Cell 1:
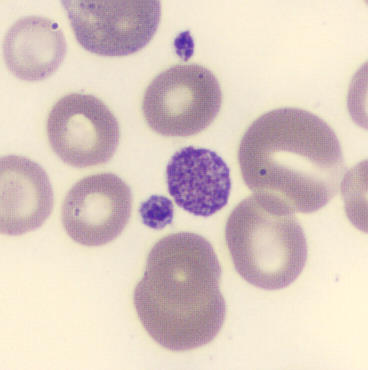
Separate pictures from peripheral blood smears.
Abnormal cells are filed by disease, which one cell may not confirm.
Giant platelet.
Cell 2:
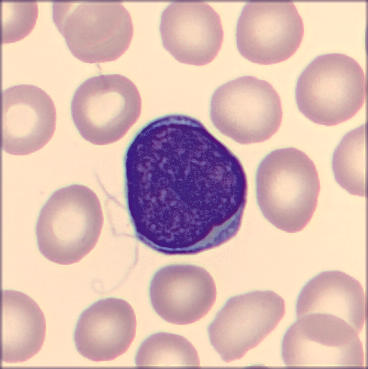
Lymphoblast.
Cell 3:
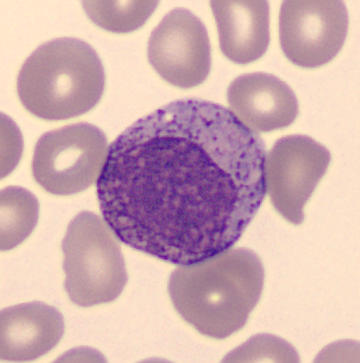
Large granular lymphocyte.
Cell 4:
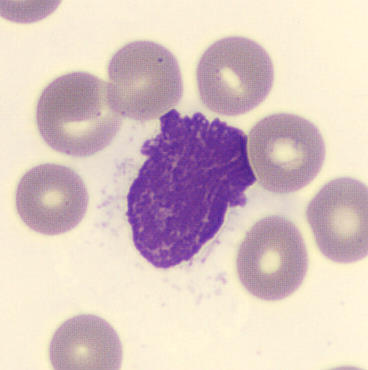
Lysed cell.
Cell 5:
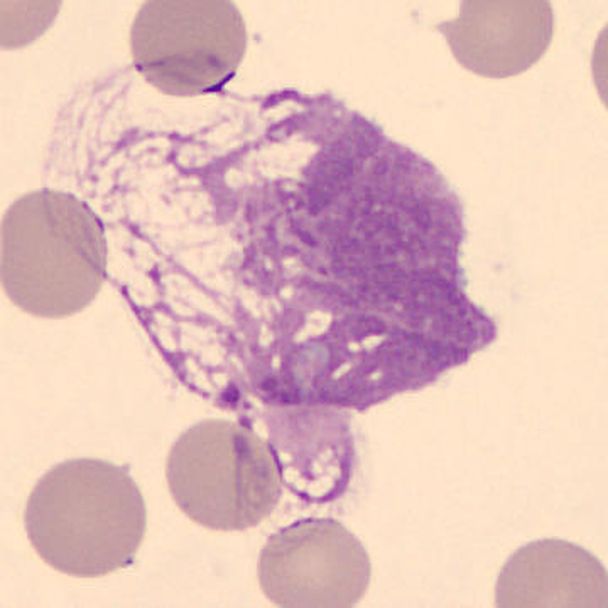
Lysed cell.
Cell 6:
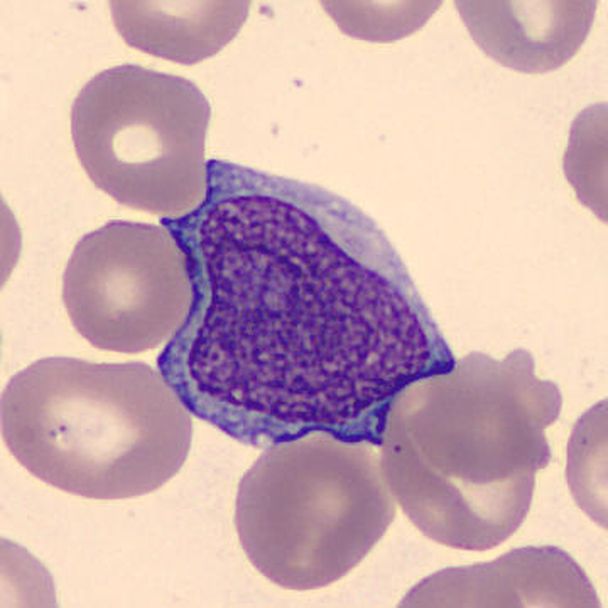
Myeloblast.